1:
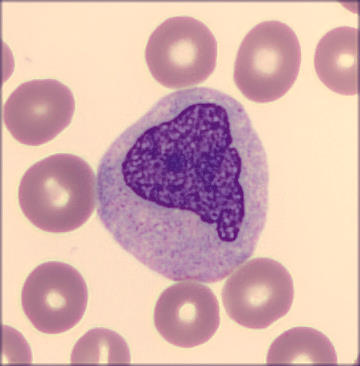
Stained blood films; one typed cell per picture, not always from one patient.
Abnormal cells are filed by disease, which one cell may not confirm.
Monocyte.
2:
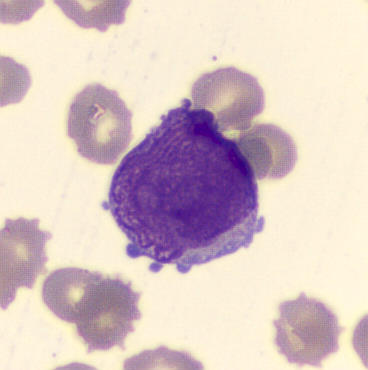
Acute promyelocytic leukemia (AML-M3) cell.